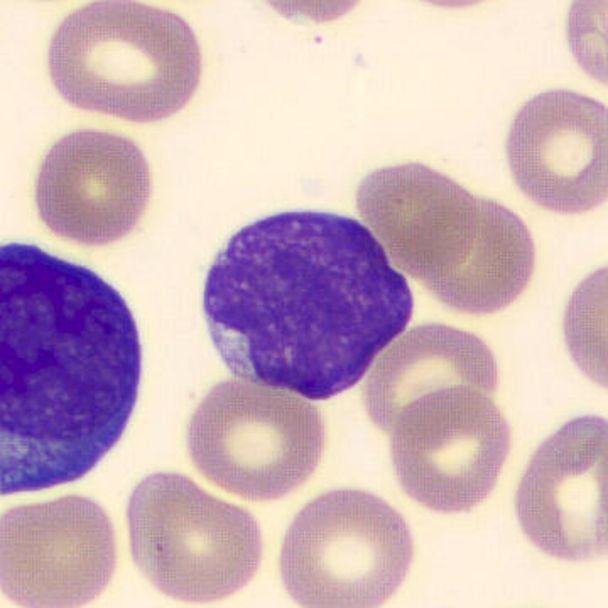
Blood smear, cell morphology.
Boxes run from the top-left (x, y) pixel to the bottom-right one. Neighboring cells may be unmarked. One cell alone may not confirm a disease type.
(197, 202) to (415, 400): undifferentiated blast